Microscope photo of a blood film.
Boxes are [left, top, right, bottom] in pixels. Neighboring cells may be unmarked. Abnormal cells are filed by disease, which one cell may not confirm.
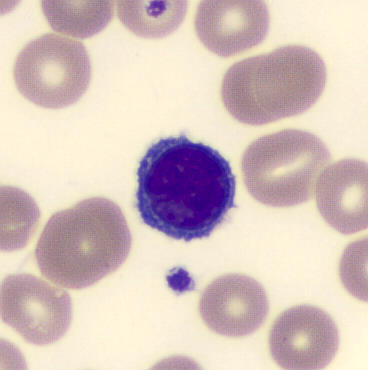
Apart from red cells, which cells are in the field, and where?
Lymphocyte: [133, 133, 237, 242]